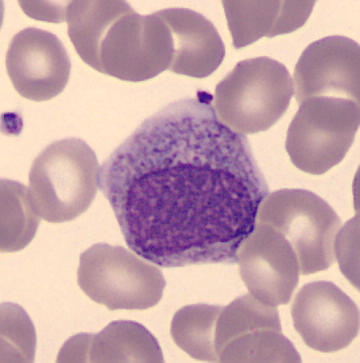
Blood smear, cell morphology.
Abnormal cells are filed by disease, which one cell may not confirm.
Cell type: myelocyte.